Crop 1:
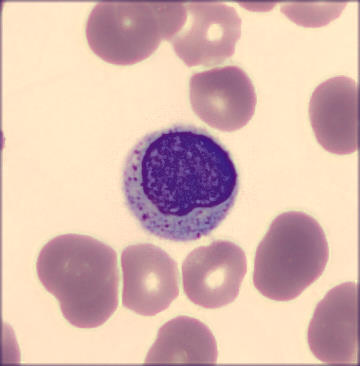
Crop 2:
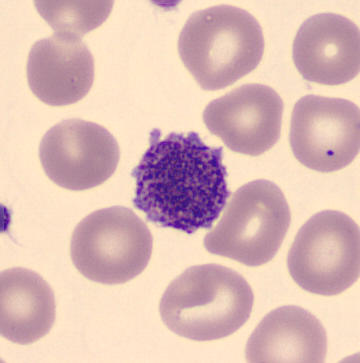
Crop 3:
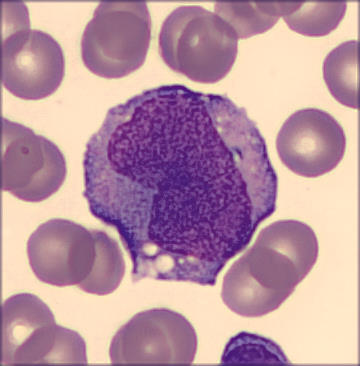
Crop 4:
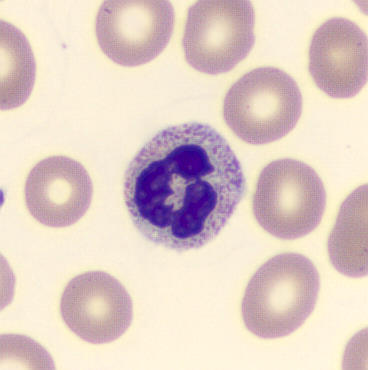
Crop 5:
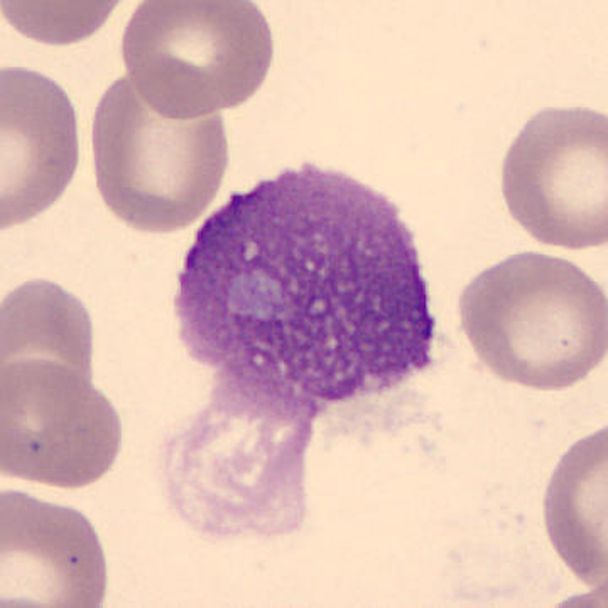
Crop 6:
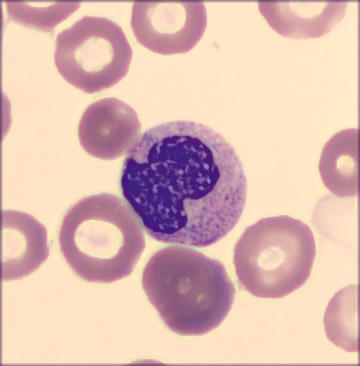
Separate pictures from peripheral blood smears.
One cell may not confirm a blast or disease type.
Crop 1: large granular lymphocyte
Crop 2: giant platelet
Crop 3: acute promyelocytic leukemia (AML-M3) cell
Crop 4: neutrophil
Crop 5: lysed cell
Crop 6: neutrophil